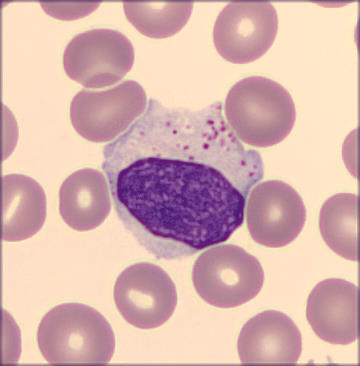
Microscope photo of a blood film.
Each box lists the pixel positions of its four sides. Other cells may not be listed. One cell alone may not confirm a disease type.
Large granular lymphocyte: left=100, top=100, right=262, bottom=259